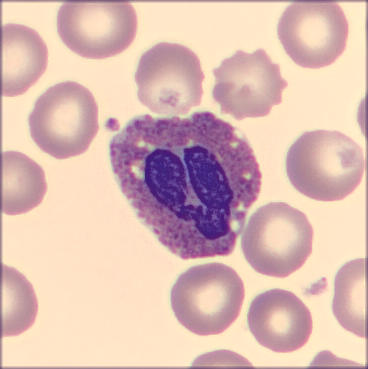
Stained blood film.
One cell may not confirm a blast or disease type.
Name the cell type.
The cell is an eosinophil.